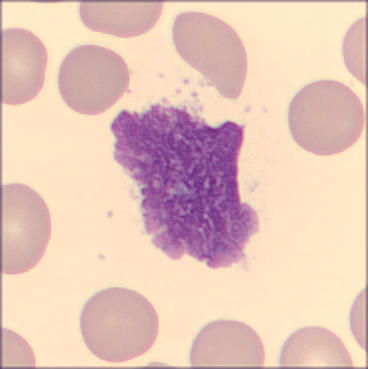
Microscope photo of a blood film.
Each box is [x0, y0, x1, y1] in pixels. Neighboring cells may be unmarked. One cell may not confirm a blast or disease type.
Lysed cell: [109, 101, 254, 269]